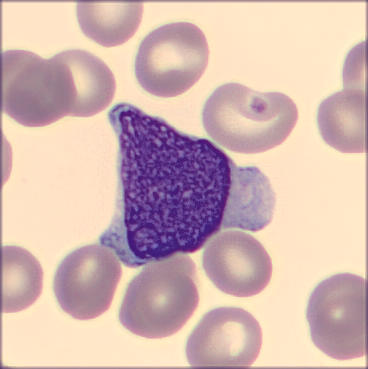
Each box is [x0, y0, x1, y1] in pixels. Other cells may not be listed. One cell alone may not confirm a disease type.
Blood smear, cell morphology.
[101, 102, 236, 268]: undifferentiated blast